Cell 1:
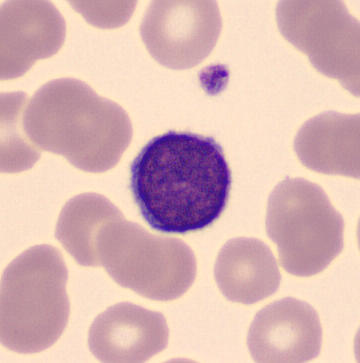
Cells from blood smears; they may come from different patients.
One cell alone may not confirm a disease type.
Marginal zone lymphoma cell.
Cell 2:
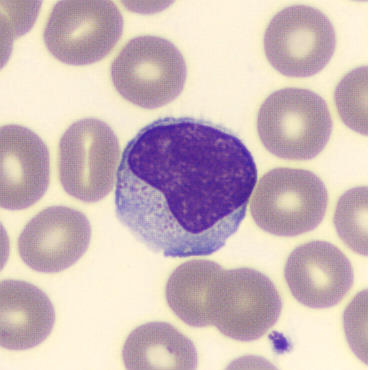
Hyperbasophilic/activated lymphocyte.
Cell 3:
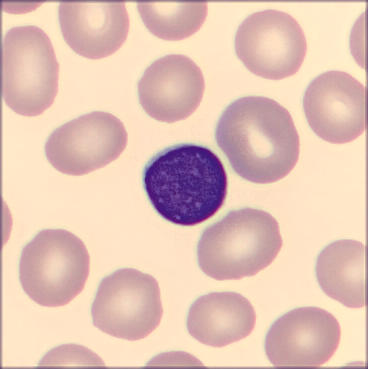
Follicular lymphoma cell.